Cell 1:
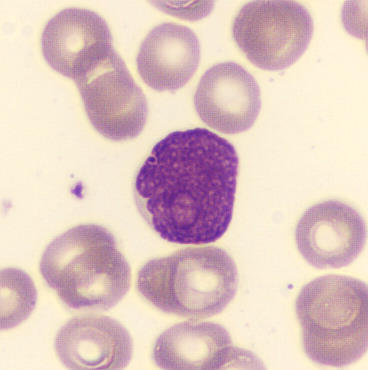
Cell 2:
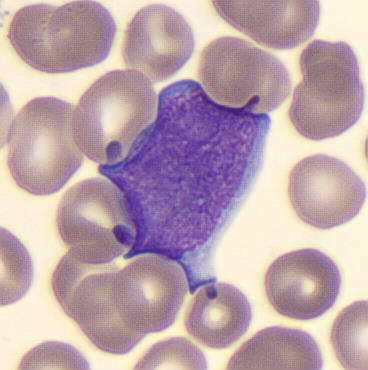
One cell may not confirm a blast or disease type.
Stained blood films; one typed cell per picture, not always from one patient.
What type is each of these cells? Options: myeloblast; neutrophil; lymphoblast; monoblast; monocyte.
Cell 1: lymphoblast
Cell 2: myeloblast